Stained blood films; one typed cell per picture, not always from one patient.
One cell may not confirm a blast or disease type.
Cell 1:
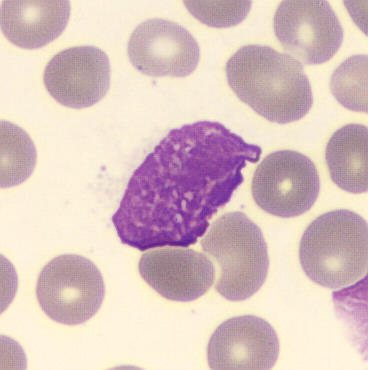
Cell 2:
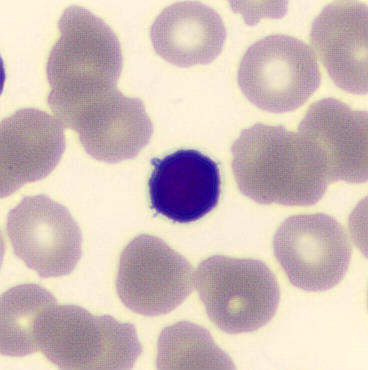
Cell 1: lysed cell
Cell 2: chronic lymphocytic leukemia cell